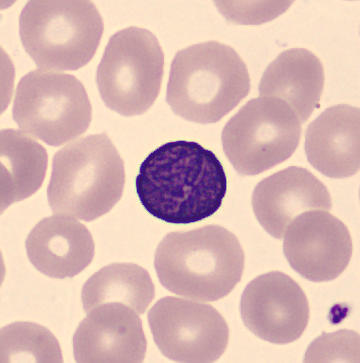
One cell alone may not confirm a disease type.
Microscope photo of a blood film.
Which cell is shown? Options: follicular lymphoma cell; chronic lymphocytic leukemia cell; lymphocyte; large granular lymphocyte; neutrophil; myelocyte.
This is a follicular lymphoma cell.